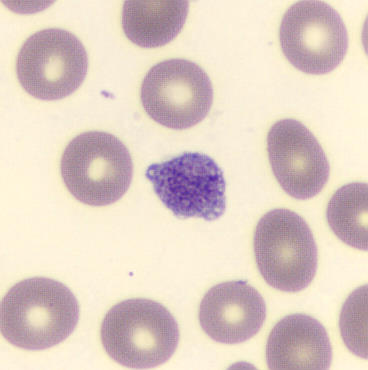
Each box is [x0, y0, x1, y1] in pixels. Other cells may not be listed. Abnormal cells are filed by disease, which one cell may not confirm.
Microscope photo of a blood film.
Giant platelet: [145, 149, 229, 221]